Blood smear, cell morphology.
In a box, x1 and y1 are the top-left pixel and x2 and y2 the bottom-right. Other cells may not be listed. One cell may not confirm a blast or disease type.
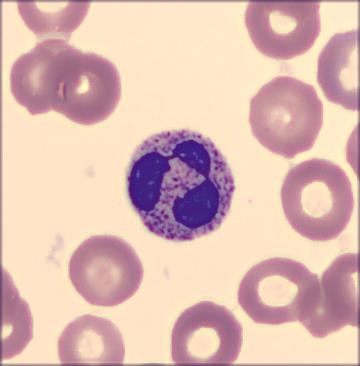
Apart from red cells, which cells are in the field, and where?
Neutrophil: x1=125 y1=126 x2=235 y2=243